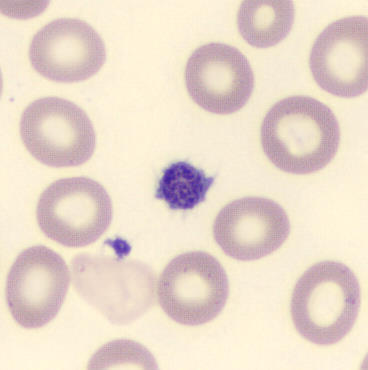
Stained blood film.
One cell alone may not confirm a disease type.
Cell type: giant platelet.